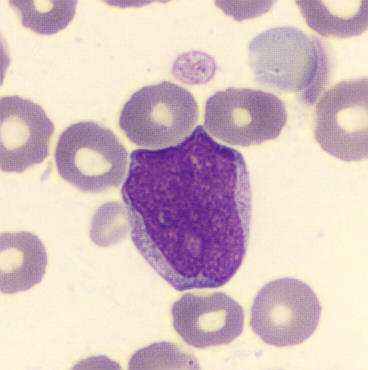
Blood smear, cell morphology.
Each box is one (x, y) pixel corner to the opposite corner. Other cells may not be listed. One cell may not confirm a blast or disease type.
Monoblast: (121, 126) to (256, 292)